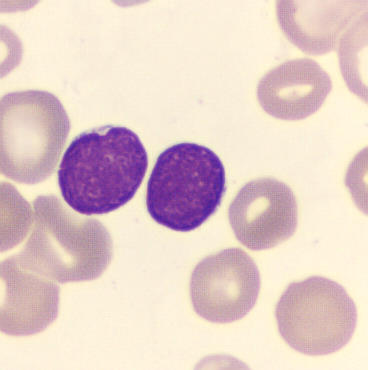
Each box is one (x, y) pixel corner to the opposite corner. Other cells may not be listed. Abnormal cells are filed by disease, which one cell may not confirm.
Microscope photo of a blood film.
Follicular lymphoma cell: (57, 123) to (148, 215)
Follicular lymphoma cell: (145, 137) to (228, 233)